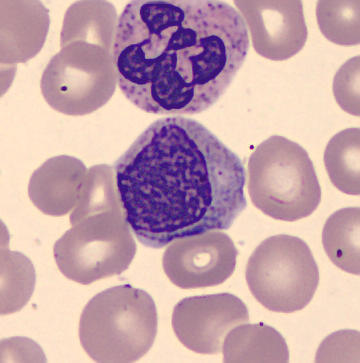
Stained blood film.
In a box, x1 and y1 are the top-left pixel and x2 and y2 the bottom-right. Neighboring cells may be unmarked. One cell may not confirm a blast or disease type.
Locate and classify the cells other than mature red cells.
Neutrophil: x1=110 y1=7 x2=245 y2=109
Myelocyte: x1=112 y1=114 x2=245 y2=250